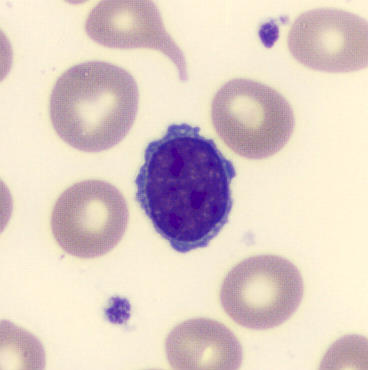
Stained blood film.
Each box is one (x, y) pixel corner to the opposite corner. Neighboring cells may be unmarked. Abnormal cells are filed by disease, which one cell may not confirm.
Lymphocyte: (133, 119) to (237, 254)